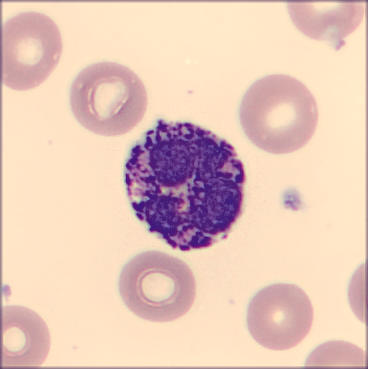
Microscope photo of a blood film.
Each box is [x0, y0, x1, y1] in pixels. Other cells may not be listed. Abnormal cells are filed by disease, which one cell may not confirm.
Basophil: [121, 118, 247, 252]